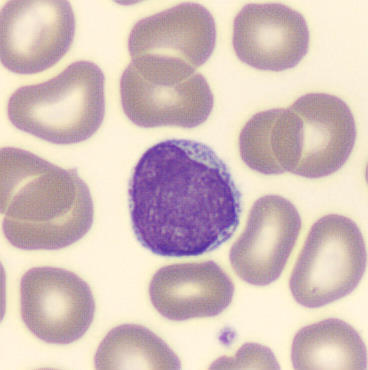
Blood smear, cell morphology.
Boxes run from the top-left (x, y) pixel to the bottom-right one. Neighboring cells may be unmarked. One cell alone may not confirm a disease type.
Large granular lymphocyte: (126, 134) to (243, 260)